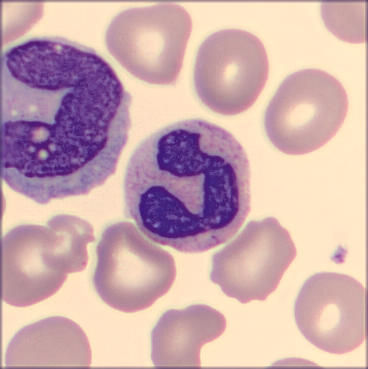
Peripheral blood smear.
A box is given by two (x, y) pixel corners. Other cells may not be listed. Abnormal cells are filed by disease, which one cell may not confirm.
Monocyte: (1, 32)-(132, 205)
Neutrophil: (122, 117)-(252, 255)